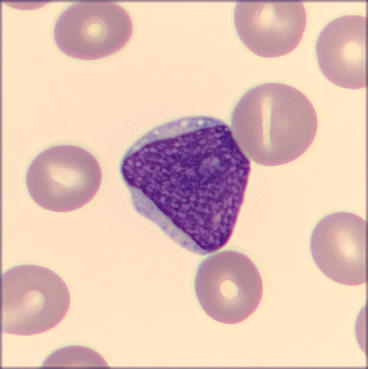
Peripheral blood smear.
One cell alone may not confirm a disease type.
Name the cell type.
Lymphoblast.